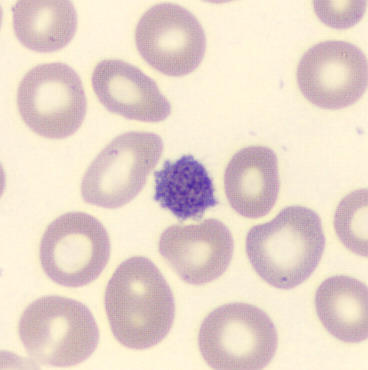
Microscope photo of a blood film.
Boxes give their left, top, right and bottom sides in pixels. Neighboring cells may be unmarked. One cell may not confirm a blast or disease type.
Giant platelet: left=153, top=155, right=218, bottom=220